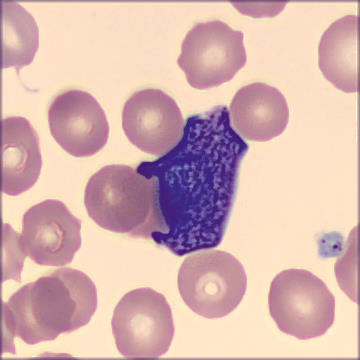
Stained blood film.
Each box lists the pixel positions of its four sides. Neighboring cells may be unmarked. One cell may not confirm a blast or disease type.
Lymphoblast: left=135, top=104, right=249, bottom=257